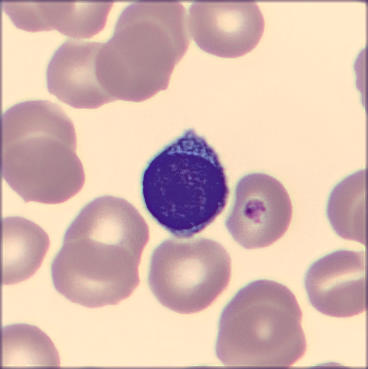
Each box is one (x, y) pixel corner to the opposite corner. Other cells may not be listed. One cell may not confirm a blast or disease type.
Blood smear, cell morphology.
Lymphocyte: (138, 128) to (229, 237)